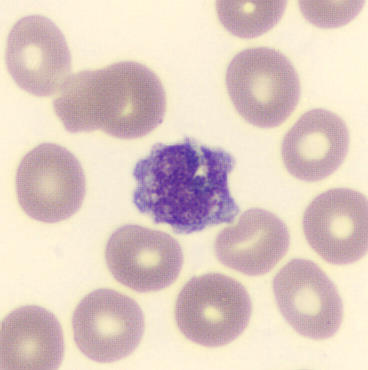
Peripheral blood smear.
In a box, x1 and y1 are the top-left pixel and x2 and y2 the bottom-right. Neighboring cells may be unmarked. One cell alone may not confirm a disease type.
x1=129 y1=135 x2=239 y2=235: giant platelet